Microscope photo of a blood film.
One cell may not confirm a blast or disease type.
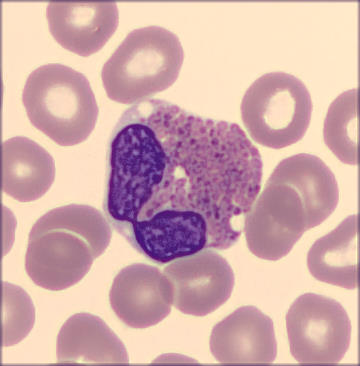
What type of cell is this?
Eosinophil.